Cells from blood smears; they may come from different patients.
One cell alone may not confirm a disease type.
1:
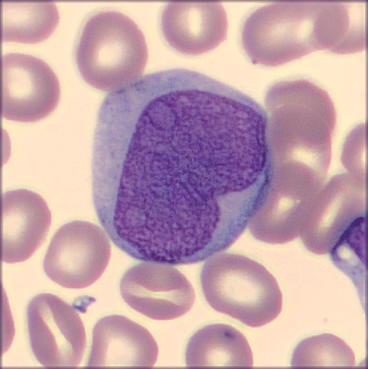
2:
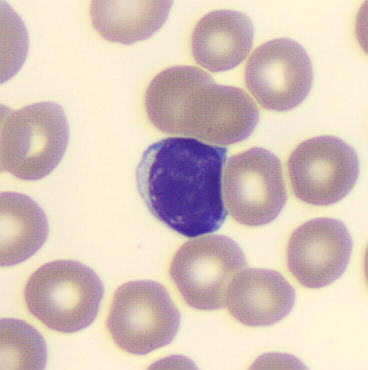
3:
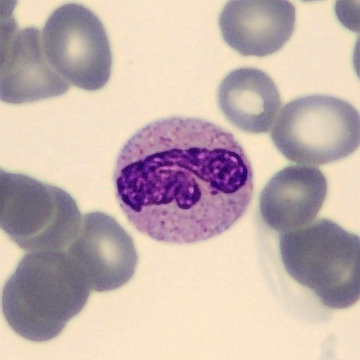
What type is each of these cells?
1: monoblast
2: chronic lymphocytic leukemia cell
3: neutrophil